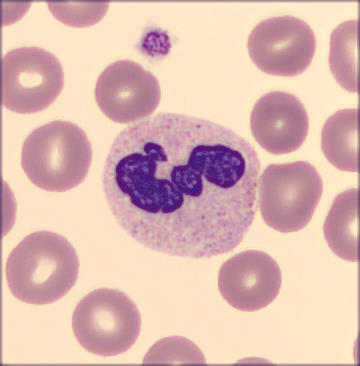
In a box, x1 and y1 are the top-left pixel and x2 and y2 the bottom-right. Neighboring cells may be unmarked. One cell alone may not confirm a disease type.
Peripheral blood smear.
Neutrophil: x1=101 y1=112 x2=261 y2=260